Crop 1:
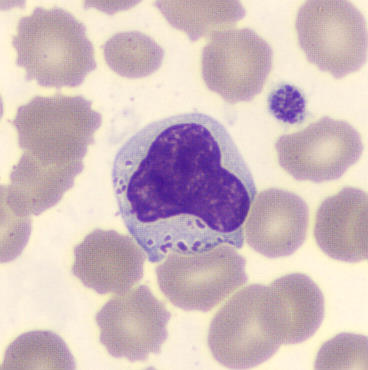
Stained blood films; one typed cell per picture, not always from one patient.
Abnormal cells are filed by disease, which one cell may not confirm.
Large granular lymphocyte.
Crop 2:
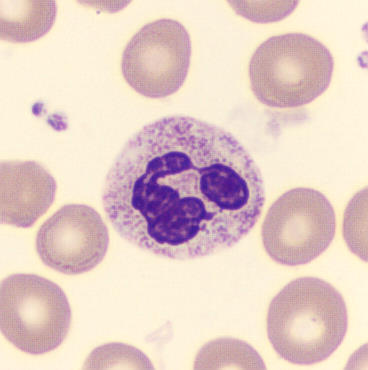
Neutrophil.